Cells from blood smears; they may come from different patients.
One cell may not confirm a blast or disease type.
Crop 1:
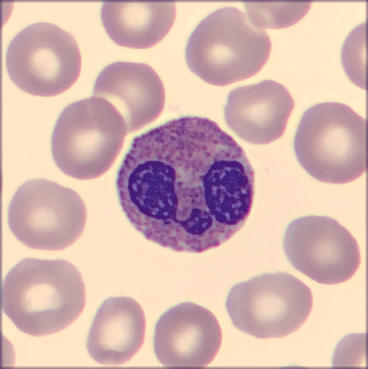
Eosinophil.
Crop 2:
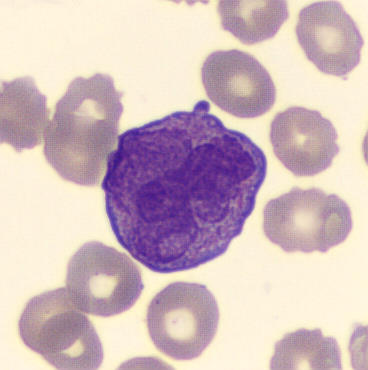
Acute promyelocytic leukemia (AML-M3) cell.